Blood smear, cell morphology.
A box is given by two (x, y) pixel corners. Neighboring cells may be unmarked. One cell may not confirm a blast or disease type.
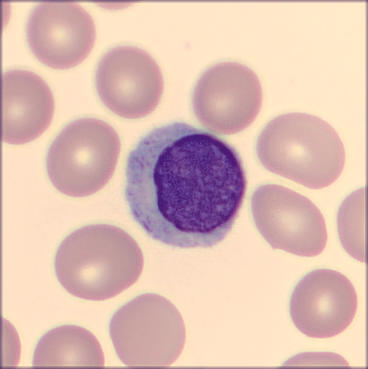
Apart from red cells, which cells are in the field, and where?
Lymphocyte: (122, 121)-(247, 249)